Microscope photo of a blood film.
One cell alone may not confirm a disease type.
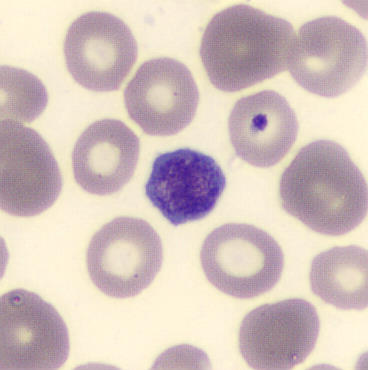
Classified as a giant platelet.